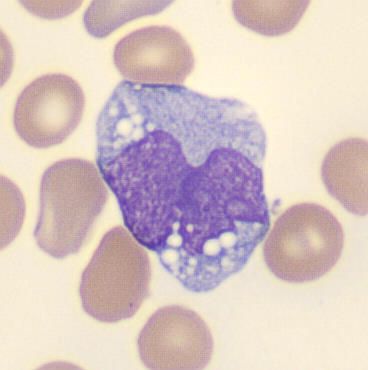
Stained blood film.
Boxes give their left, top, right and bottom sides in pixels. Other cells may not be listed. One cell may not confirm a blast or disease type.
Monocyte: left=90, top=66, right=279, bottom=295